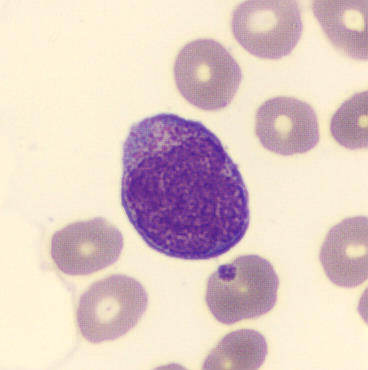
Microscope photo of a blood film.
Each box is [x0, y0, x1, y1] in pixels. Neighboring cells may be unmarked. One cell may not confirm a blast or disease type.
Acute promyelocytic leukemia (AML-M3) cell: [117, 112, 254, 262]